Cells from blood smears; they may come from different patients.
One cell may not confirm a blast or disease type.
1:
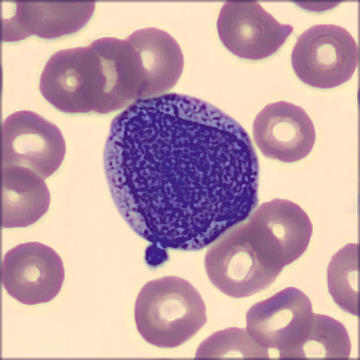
Acute promyelocytic leukemia (AML-M3) cell.
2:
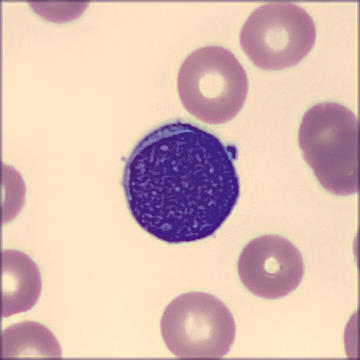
Undifferentiated blast.